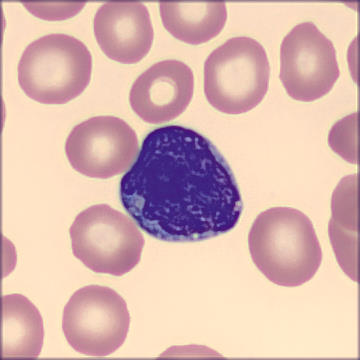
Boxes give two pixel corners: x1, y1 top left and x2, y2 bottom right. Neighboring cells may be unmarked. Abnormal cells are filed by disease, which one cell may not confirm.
Stained blood film.
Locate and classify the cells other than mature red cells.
Undifferentiated blast: x1=118 y1=123 x2=244 y2=245